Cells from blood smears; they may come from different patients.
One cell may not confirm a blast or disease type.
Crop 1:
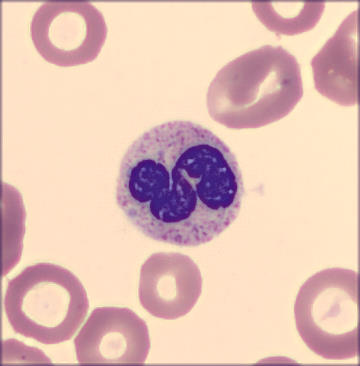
Neutrophil.
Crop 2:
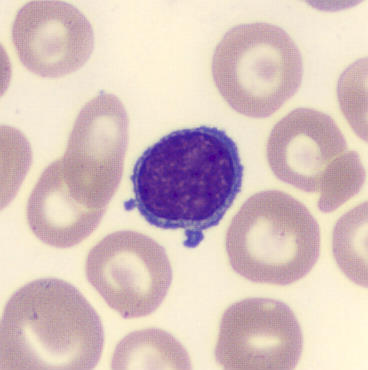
Lymphocyte.